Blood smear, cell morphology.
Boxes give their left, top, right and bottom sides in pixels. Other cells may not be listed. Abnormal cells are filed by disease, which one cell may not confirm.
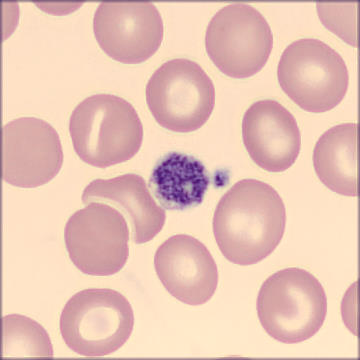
Giant platelet: left=149, top=150, right=210, bottom=208